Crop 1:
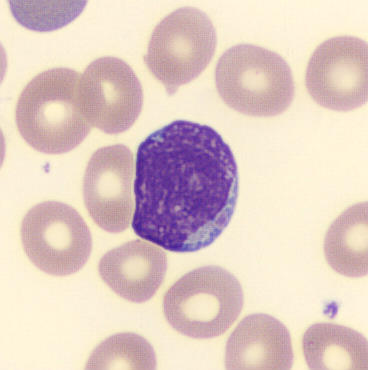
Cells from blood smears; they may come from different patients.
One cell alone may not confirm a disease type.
Mantle cell lymphoma cell.
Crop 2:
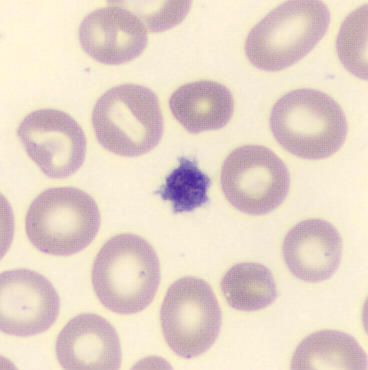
Giant platelet.
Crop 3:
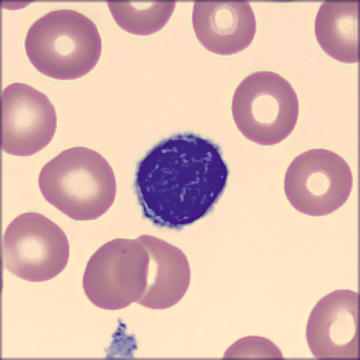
Chronic lymphocytic leukemia cell.
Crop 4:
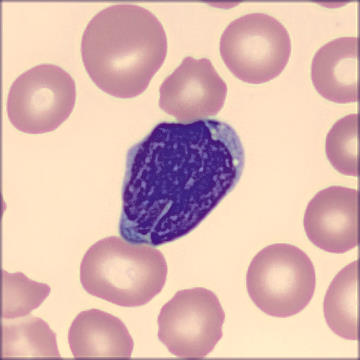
Undifferentiated blast.